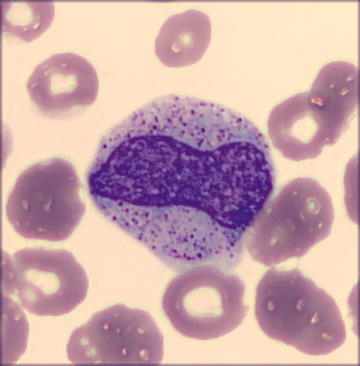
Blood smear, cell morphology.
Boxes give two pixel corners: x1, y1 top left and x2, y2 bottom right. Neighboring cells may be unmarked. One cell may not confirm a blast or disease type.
Metamyelocyte: x1=84 y1=89 x2=275 y2=270